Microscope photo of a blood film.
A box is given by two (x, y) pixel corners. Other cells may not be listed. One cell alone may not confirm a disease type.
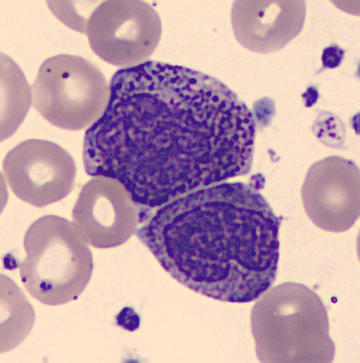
(80, 57)-(253, 233): promyelocyte
(142, 190)-(275, 306): metamyelocyte